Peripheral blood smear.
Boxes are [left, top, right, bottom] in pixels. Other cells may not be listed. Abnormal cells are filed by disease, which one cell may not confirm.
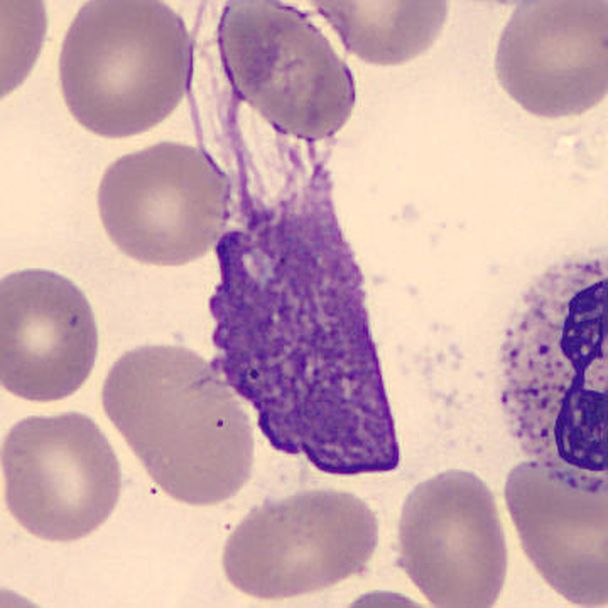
Lysed cell: [205, 113, 386, 598]